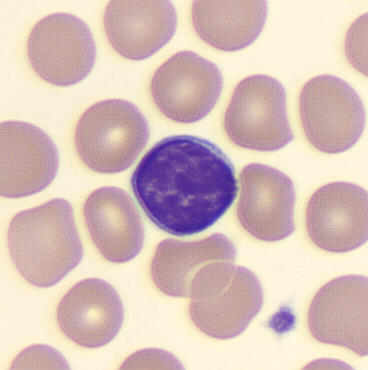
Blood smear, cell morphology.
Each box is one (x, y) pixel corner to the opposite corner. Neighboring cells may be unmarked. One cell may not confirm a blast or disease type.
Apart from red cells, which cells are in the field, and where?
Chronic lymphocytic leukemia cell: (129, 132) to (240, 236)